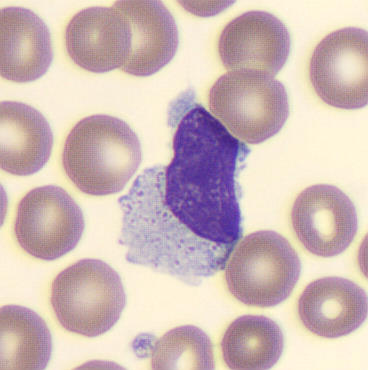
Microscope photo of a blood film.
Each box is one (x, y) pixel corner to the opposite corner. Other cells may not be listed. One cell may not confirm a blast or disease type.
Large granular lymphocyte: (117, 88) to (253, 289)